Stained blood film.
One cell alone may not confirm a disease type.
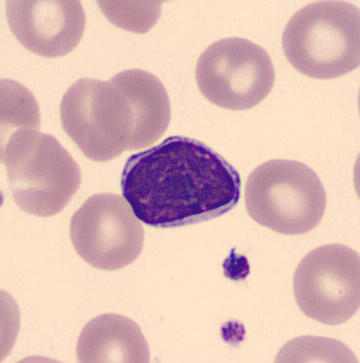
Cell type: chronic lymphocytic leukemia cell.